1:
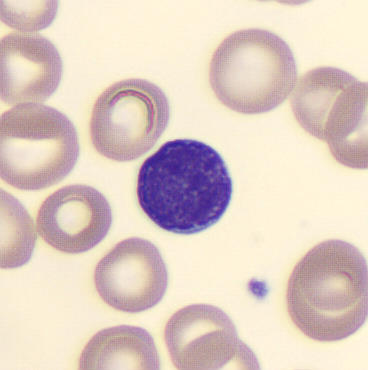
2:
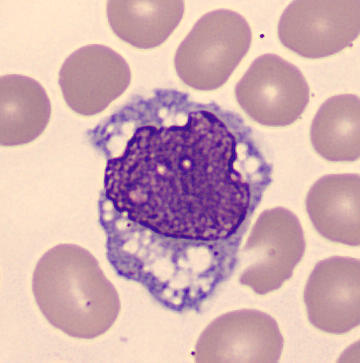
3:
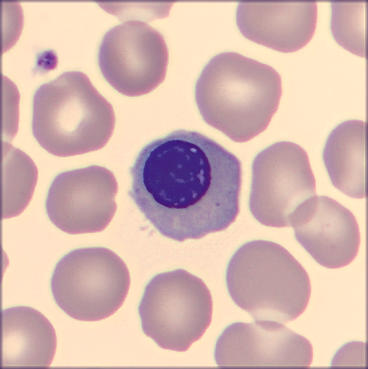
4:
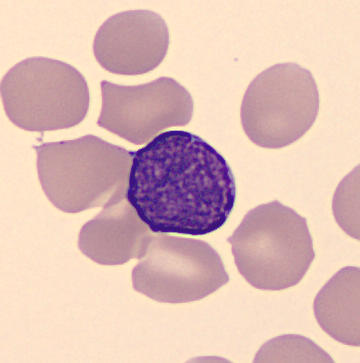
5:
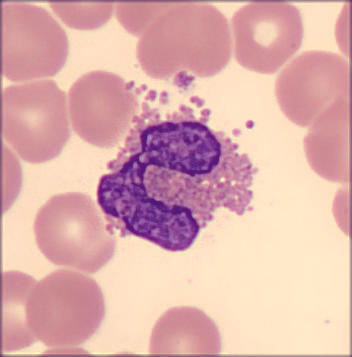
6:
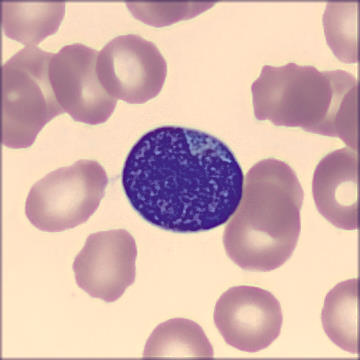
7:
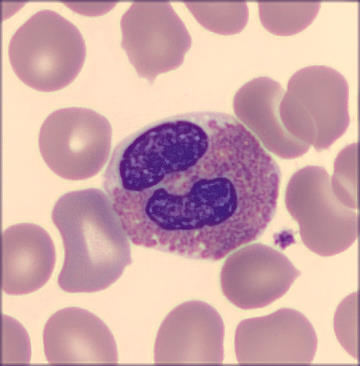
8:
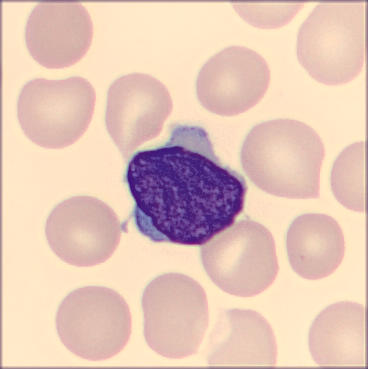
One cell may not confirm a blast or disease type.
Separate pictures from peripheral blood smears.
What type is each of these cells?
1: lymphoblast
2: monoblast
3: erythroblast
4: follicular lymphoma cell
5: eosinophil
6: undifferentiated blast
7: eosinophil
8: Sézary cell